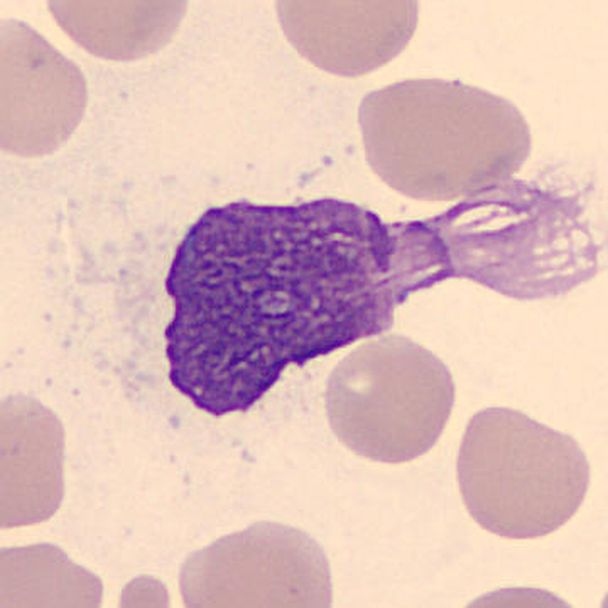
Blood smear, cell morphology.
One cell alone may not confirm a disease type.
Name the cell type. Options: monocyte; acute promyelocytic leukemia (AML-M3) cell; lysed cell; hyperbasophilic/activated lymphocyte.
The cell is a lysed cell.